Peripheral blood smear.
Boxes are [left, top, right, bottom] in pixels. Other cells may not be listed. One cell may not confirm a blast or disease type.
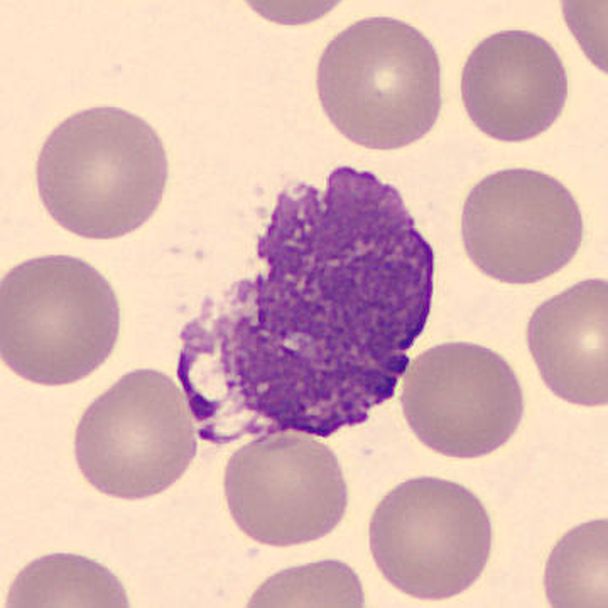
[184, 168, 437, 444]: lysed cell